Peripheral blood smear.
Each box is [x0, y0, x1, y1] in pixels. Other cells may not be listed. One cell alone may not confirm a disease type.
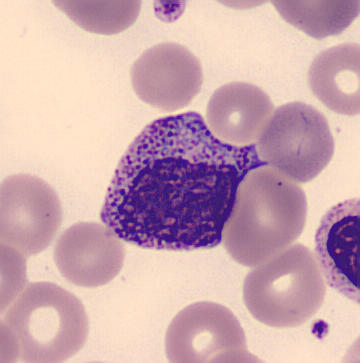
Myelocyte: [98, 111, 247, 254]